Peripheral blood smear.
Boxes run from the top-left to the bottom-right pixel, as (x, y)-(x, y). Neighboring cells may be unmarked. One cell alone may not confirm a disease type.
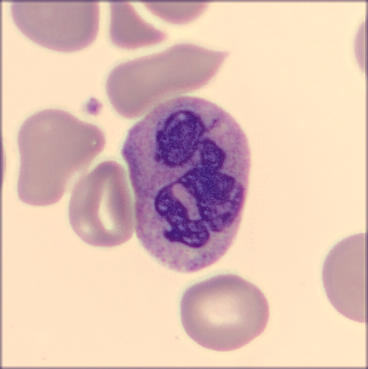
Neutrophil: (121, 96)-(254, 274)